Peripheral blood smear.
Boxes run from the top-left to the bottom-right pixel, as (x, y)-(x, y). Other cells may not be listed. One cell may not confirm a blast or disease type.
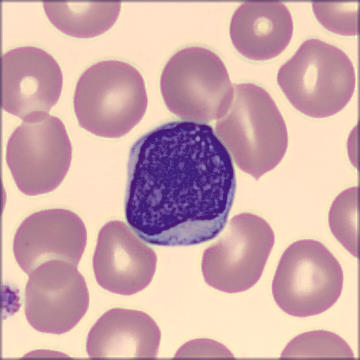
Chronic lymphocytic leukemia cell: (123, 119)-(237, 249)